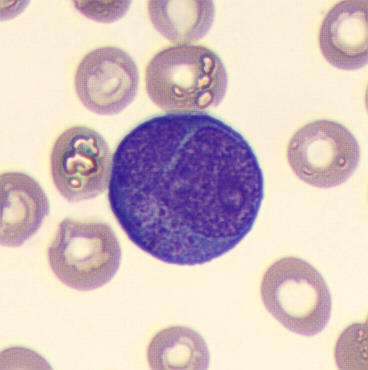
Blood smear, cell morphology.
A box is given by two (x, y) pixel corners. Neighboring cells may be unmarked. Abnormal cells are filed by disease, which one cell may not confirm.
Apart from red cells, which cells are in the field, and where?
Acute promyelocytic leukemia (AML-M3) cell: (104, 106)-(270, 270)